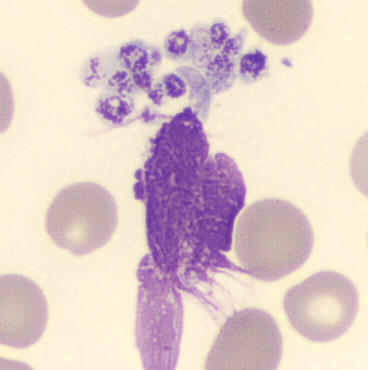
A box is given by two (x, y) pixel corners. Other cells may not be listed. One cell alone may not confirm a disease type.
Microscope photo of a blood film.
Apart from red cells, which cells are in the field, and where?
Lysed cell: (133, 96)-(247, 297)